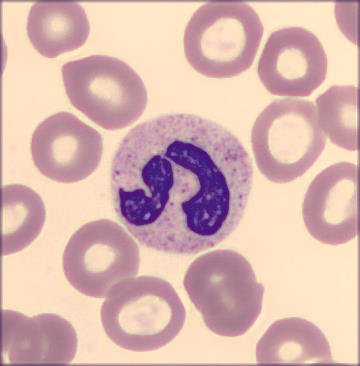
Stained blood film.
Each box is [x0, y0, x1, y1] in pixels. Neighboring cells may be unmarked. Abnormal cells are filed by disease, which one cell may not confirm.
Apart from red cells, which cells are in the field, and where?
Neutrophil: [108, 112, 252, 258]